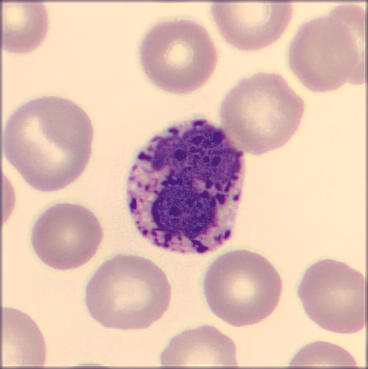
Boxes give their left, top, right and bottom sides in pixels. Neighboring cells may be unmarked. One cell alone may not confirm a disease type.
Stained blood film.
Basophil: left=123, top=117, right=246, bottom=256